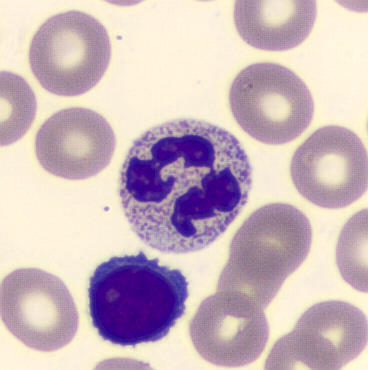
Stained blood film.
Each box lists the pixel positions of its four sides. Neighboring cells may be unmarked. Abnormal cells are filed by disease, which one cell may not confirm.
left=85, top=249, right=189, bottom=347: lymphocyte
left=116, top=115, right=255, bottom=258: neutrophil